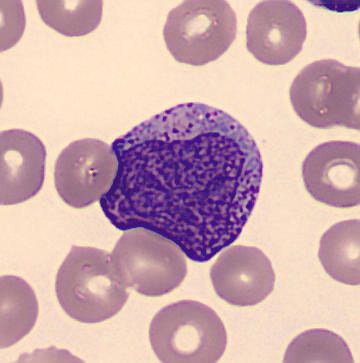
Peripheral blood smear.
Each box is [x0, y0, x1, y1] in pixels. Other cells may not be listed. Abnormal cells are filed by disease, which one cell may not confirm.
Promyelocyte: [97, 100, 265, 264]